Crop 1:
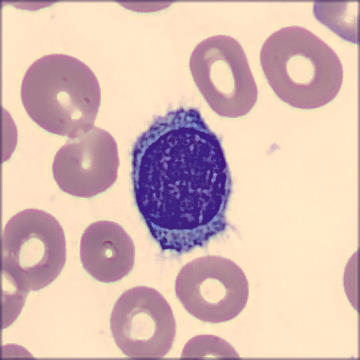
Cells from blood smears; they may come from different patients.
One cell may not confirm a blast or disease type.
Mantle cell lymphoma cell.
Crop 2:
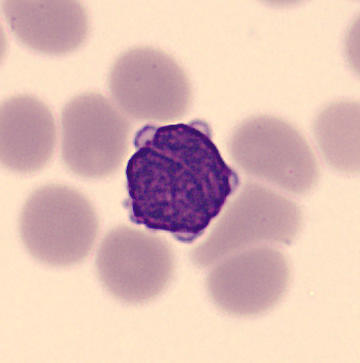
Sézary cell.
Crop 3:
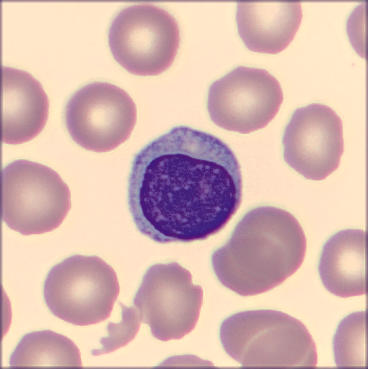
Lymphocyte.